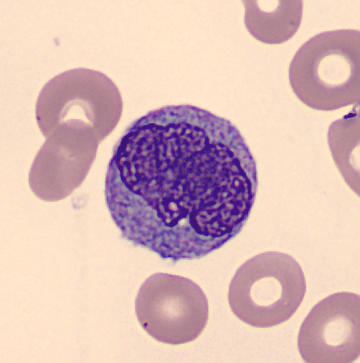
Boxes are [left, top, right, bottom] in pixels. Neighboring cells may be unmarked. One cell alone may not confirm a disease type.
Blood smear, cell morphology.
Monoblast: [102, 102, 260, 263]